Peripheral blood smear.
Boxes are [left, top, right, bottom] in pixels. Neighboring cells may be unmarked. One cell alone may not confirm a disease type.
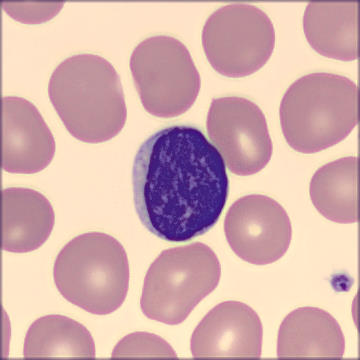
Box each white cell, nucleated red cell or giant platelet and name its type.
Chronic lymphocytic leukemia cell: [131, 122, 229, 242]